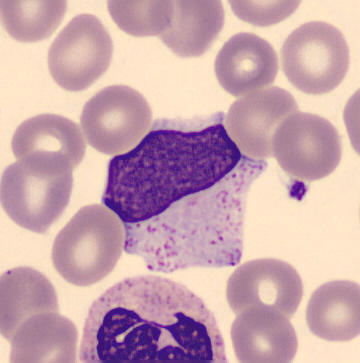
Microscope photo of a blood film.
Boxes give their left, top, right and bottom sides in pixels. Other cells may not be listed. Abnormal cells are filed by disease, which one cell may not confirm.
Large granular lymphocyte: left=98, top=112, right=265, bottom=273